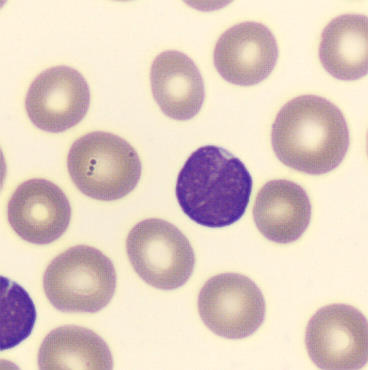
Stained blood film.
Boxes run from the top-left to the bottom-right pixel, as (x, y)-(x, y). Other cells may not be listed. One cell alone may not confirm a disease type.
Follicular lymphoma cell: (171, 141)-(253, 230)